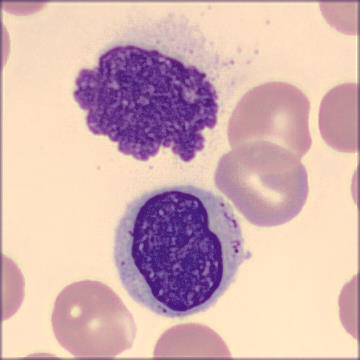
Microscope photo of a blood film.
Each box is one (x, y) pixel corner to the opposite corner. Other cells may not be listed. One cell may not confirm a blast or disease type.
Large granular lymphocyte: (113, 182) to (244, 320)